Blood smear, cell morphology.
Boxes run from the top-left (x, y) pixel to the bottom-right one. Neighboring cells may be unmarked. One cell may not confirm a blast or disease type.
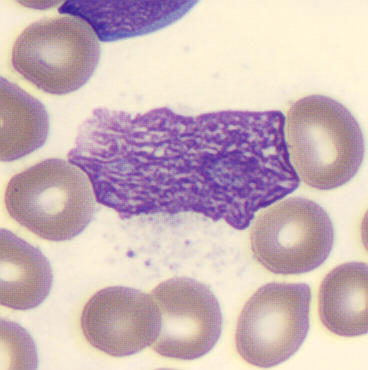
(72, 99) to (299, 238): lysed cell